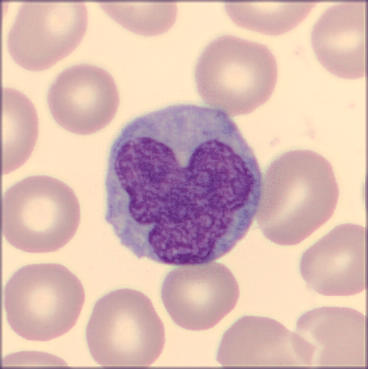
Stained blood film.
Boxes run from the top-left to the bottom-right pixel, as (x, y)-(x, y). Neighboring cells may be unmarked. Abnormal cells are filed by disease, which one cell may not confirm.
(101, 103)-(263, 267): monocyte